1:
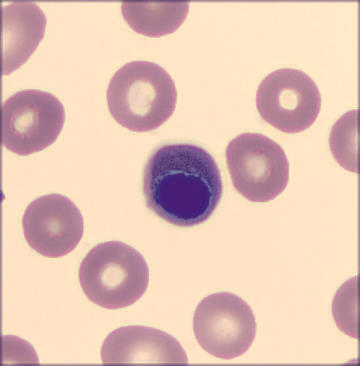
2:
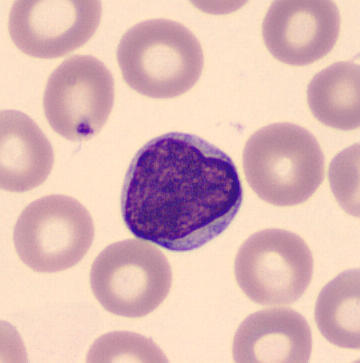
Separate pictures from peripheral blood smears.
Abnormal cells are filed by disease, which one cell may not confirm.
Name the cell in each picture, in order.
1: erythroblast
2: chronic lymphocytic leukemia cell